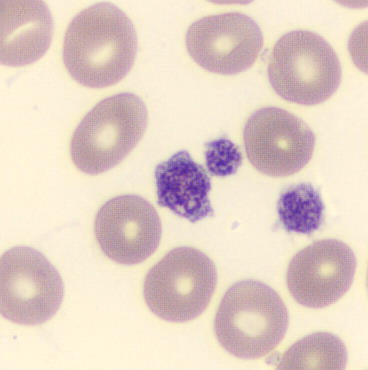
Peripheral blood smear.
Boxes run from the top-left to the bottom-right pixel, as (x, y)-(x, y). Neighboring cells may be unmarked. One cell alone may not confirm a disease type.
(151, 149)-(214, 221): giant platelet
(254, 167)-(329, 261): giant platelet